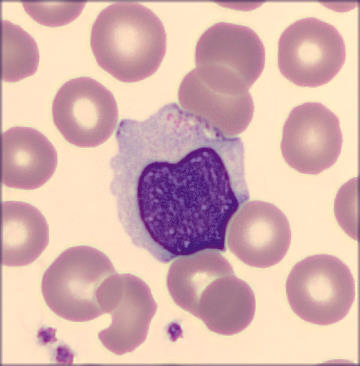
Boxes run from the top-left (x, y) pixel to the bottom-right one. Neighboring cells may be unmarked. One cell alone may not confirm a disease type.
Stained blood film.
Large granular lymphocyte: (107, 103) to (247, 264)